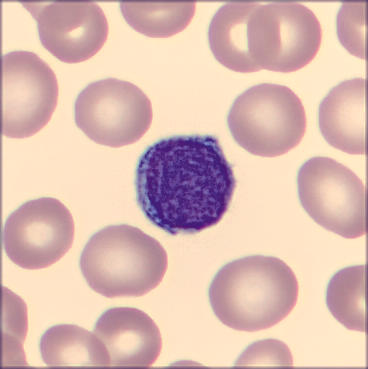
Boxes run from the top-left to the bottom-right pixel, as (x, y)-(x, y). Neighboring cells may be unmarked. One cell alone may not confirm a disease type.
Peripheral blood smear.
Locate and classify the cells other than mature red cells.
Lymphocyte: (132, 131)-(235, 235)